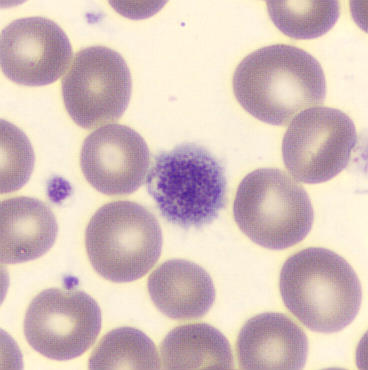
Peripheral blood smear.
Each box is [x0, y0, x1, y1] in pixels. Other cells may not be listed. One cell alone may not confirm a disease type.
Giant platelet: [147, 140, 229, 231]